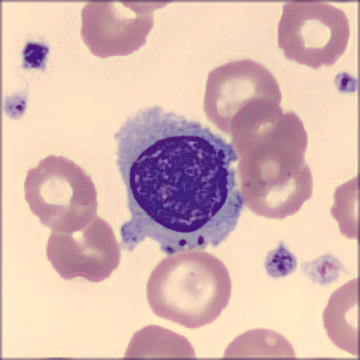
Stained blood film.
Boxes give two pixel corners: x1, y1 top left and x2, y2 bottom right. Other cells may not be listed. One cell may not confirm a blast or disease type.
Large granular lymphocyte: x1=115 y1=104 x2=242 y2=255